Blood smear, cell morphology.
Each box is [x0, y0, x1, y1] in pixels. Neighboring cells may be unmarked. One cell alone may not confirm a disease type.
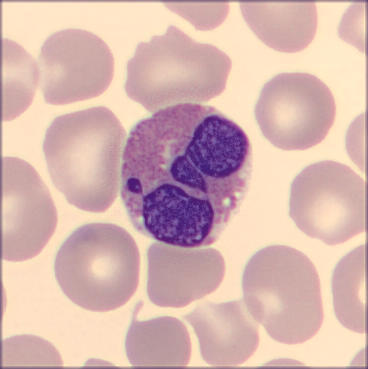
Eosinophil: [119, 101, 253, 250]